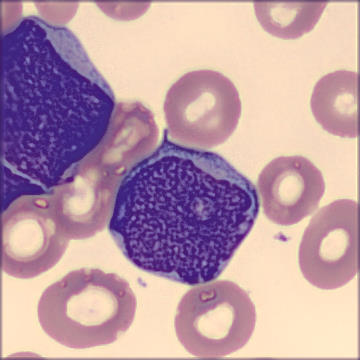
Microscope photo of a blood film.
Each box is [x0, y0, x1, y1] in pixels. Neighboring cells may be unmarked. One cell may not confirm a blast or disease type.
Undifferentiated blast: [1, 5, 100, 183]
Undifferentiated blast: [107, 135, 259, 286]